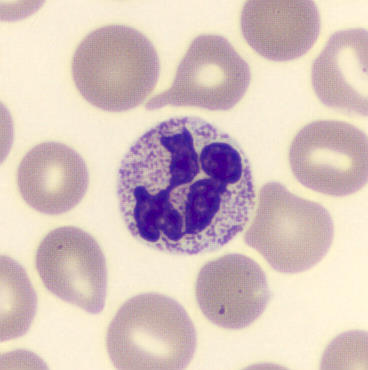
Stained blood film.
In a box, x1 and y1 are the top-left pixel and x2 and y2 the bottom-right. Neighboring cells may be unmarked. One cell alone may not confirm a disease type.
Neutrophil: x1=114 y1=114 x2=258 y2=260